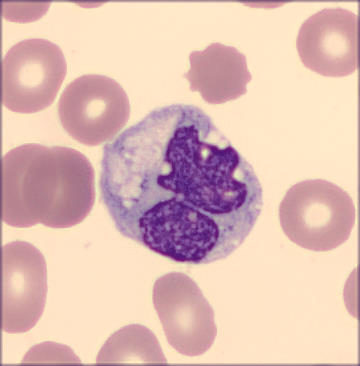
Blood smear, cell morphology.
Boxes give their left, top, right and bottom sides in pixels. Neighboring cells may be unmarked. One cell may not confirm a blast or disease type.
left=97, top=103, right=263, bottom=266: monocyte